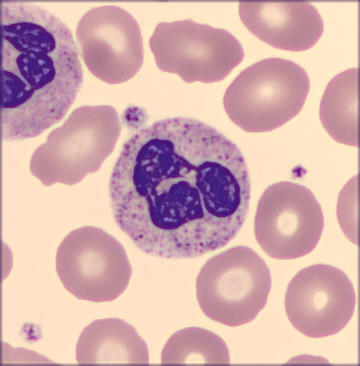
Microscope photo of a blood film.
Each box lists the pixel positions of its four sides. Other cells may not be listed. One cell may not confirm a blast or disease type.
Neutrophil: left=107, top=116, right=251, bottom=262